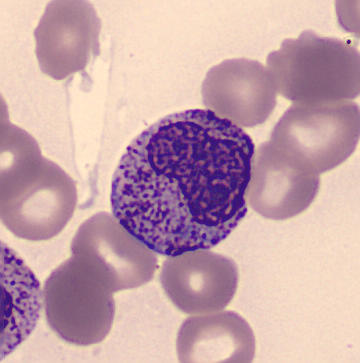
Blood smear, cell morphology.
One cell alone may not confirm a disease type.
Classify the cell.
The cell is a myelocyte.